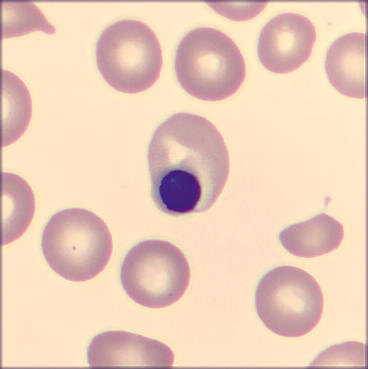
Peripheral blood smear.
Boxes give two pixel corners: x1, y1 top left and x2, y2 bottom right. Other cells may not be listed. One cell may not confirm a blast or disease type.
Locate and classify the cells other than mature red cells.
Erythroblast: x1=145 y1=110 x2=229 y2=214